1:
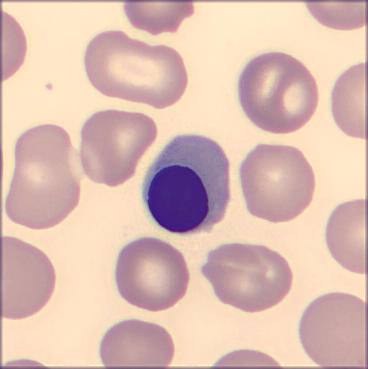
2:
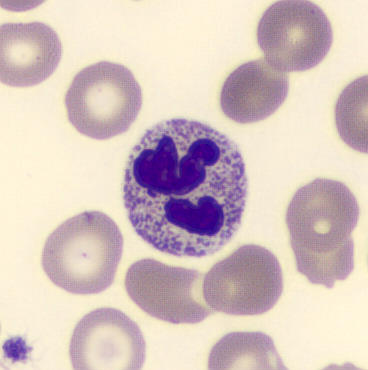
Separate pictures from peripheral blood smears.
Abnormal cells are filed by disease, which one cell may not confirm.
1: erythroblast
2: neutrophil